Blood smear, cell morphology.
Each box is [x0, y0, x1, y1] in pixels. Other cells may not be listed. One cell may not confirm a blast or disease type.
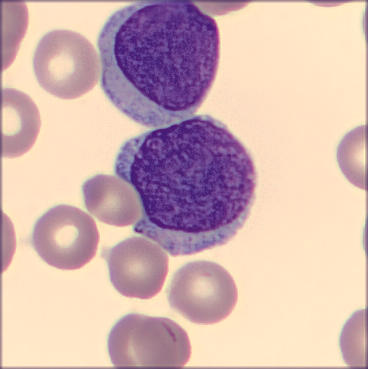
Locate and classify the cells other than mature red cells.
Undifferentiated blast: [96, 0, 221, 131]
Undifferentiated blast: [113, 114, 258, 258]